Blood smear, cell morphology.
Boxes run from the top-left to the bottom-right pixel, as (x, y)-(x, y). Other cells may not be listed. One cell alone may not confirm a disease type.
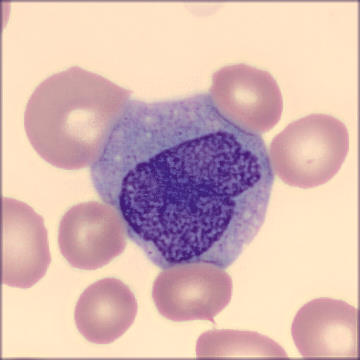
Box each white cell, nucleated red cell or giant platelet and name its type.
Monocyte: (89, 94)-(277, 272)